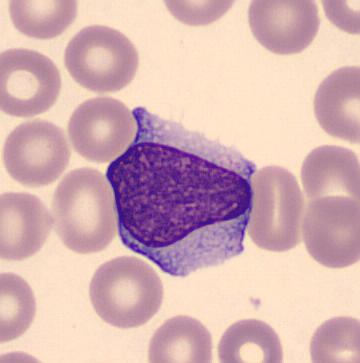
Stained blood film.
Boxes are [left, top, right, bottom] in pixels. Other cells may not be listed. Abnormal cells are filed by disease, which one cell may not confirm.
[102, 108, 257, 277]: hyperbasophilic/activated lymphocyte